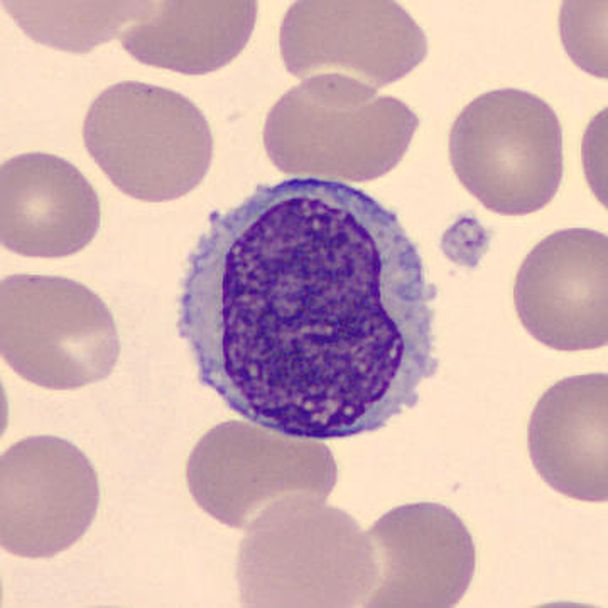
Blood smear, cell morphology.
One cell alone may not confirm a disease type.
Marginal zone lymphoma cell.